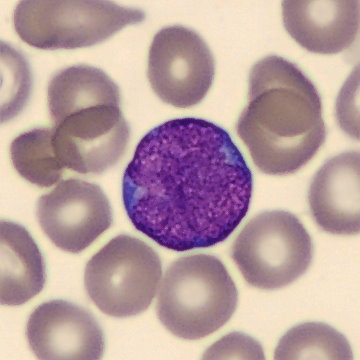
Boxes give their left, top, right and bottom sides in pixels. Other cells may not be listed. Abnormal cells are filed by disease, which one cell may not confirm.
Peripheral blood smear.
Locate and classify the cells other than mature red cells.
Undifferentiated blast: left=118, top=114, right=256, bottom=254